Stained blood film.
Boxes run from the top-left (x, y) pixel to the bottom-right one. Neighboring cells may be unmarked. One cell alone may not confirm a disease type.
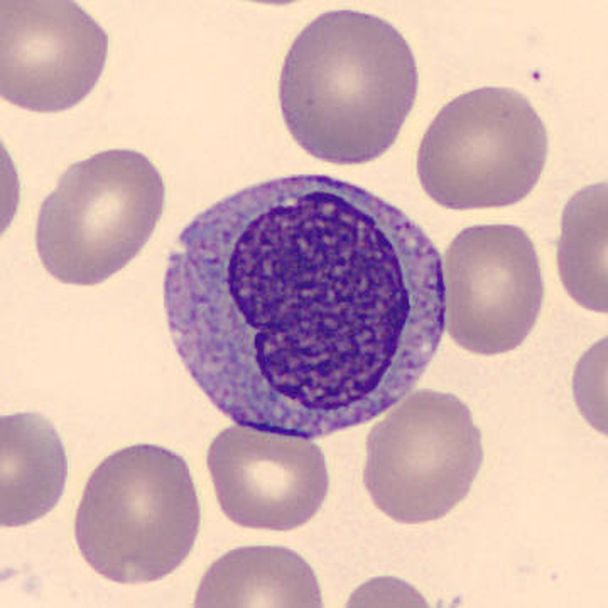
Monocyte: (161, 172) to (445, 442)